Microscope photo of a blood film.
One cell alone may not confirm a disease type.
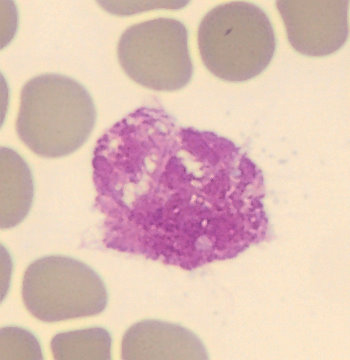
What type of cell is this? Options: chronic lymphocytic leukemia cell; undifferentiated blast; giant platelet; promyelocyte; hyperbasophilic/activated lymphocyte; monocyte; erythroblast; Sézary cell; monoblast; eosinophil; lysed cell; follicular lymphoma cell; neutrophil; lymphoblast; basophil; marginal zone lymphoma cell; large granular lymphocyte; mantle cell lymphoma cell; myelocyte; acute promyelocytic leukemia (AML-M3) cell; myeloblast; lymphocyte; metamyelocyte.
The cell is a lysed cell.